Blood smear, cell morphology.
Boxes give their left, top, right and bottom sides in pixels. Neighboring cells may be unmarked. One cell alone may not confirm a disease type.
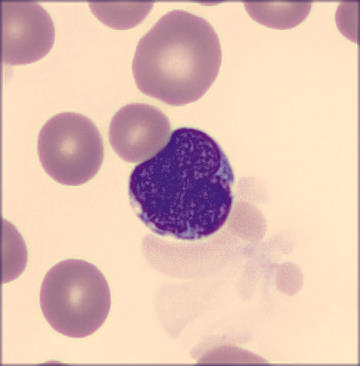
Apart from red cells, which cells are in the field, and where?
Follicular lymphoma cell: left=127, top=123, right=236, bottom=255